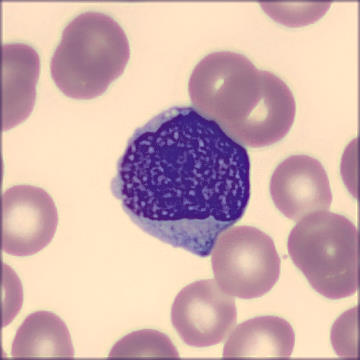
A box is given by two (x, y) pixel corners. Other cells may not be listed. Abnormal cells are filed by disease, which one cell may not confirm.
Stained blood film.
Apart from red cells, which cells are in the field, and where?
Undifferentiated blast: (112, 104)-(252, 257)